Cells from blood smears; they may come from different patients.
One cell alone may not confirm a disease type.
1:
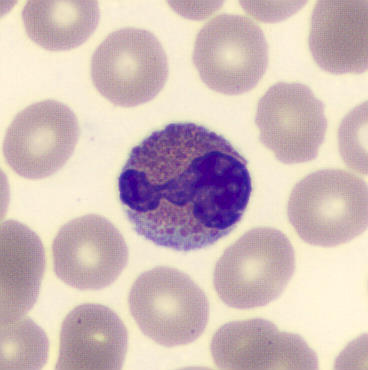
Eosinophil.
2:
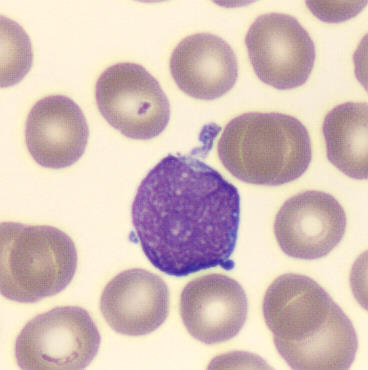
Lymphoblast.
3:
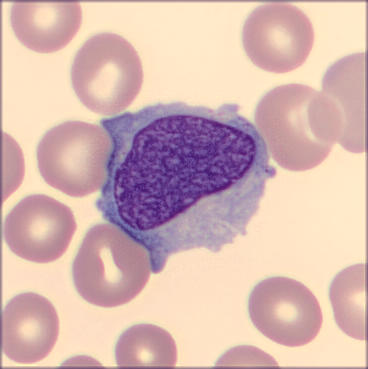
Hyperbasophilic/activated lymphocyte.